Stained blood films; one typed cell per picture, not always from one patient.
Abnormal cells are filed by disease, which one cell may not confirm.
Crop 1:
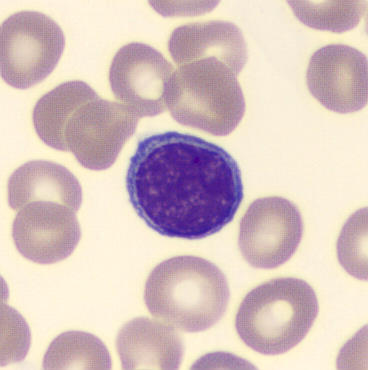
Marginal zone lymphoma cell.
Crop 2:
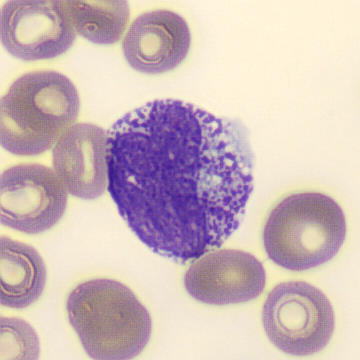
Acute promyelocytic leukemia (AML-M3) cell.